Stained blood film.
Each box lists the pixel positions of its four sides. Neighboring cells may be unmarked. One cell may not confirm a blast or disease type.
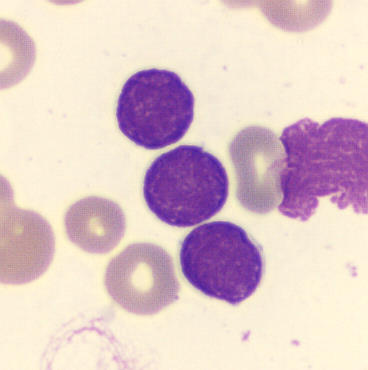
4 cells are marked: follicular lymphoma cell (3) and lysed cell (1).
left=114, top=63, right=195, bottom=148: follicular lymphoma cell
left=141, top=142, right=229, bottom=227: follicular lymphoma cell
left=176, top=219, right=266, bottom=304: follicular lymphoma cell
left=265, top=113, right=368, bottom=224: lysed cell